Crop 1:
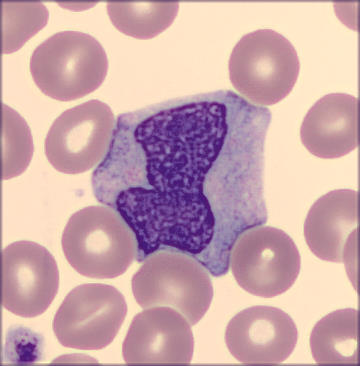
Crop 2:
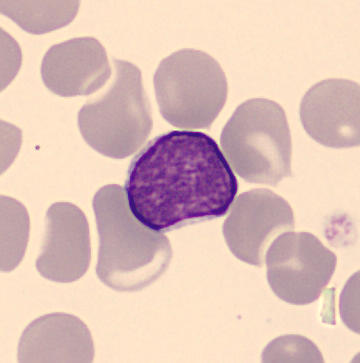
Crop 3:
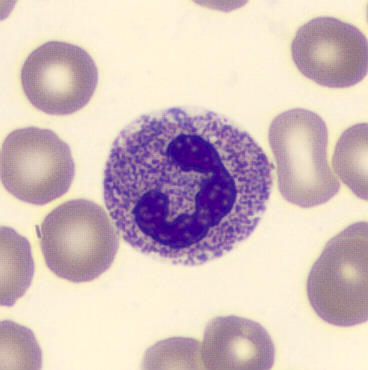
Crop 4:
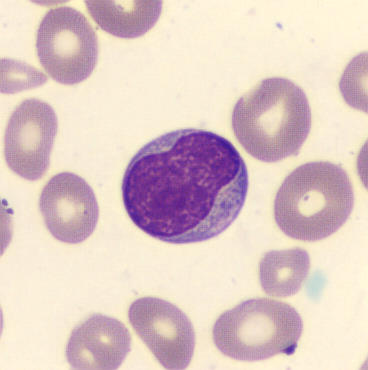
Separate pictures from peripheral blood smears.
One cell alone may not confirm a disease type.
Crop 1: monocyte
Crop 2: follicular lymphoma cell
Crop 3: neutrophil
Crop 4: lymphocyte